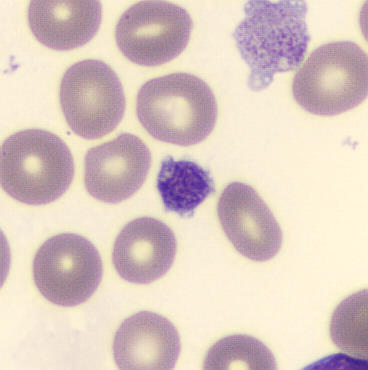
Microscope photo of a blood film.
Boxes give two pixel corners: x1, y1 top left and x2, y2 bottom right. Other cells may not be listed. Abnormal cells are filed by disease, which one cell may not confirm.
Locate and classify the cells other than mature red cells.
Giant platelet: x1=145 y1=135 x2=224 y2=225
Giant platelet: x1=219 y1=0 x2=306 y2=86